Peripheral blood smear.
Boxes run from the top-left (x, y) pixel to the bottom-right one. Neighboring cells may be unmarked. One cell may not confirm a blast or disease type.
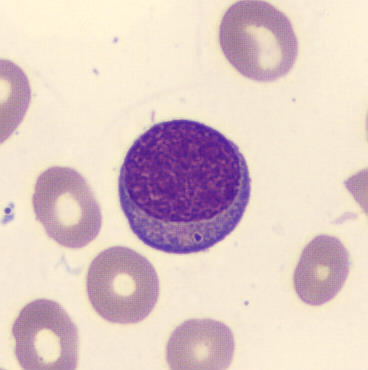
Hyperbasophilic/activated lymphocyte: (115, 117) to (255, 258)